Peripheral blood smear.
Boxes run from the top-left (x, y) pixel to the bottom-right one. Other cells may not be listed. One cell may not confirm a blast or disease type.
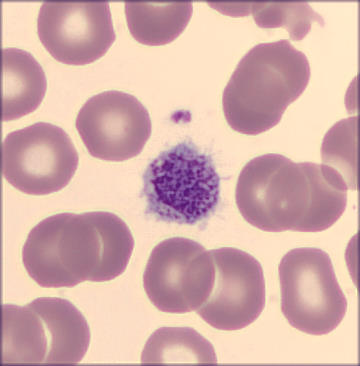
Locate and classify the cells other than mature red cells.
Giant platelet: (141, 139) to (221, 226)